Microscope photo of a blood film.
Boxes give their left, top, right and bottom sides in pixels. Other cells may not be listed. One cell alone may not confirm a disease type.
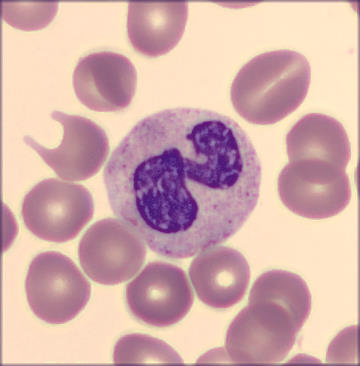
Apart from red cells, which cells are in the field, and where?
Neutrophil: left=104, top=104, right=262, bottom=259